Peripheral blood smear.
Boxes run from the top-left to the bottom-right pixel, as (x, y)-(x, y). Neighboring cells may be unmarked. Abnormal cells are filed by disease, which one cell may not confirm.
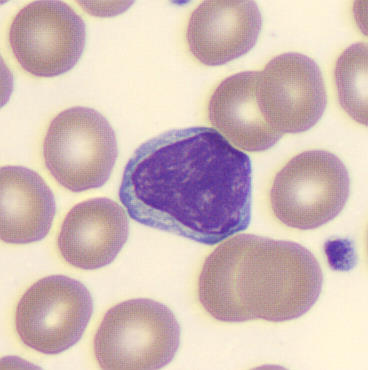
(118, 122)-(256, 247): chronic lymphocytic leukemia cell